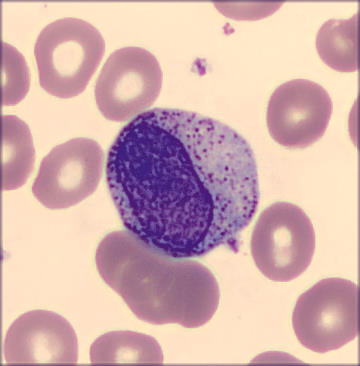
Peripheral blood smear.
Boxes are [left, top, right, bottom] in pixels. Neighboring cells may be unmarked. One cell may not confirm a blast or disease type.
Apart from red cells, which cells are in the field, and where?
Myelocyte: [103, 105, 260, 258]